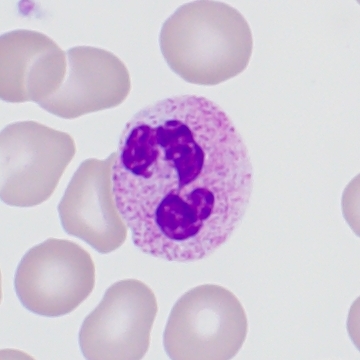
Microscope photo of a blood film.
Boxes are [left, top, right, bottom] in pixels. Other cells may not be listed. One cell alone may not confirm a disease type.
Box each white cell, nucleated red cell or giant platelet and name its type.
Neutrophil: [101, 90, 258, 265]